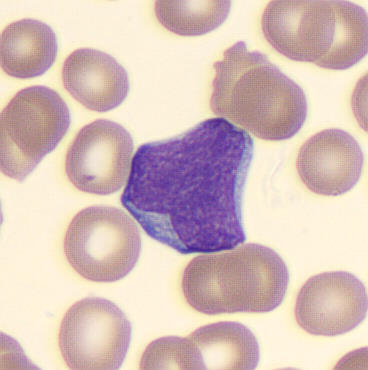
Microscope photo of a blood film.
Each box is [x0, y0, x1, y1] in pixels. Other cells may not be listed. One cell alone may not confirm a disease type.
Mantle cell lymphoma cell: [120, 115, 259, 260]